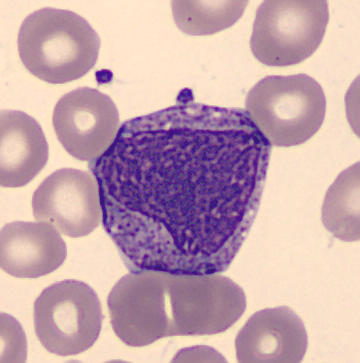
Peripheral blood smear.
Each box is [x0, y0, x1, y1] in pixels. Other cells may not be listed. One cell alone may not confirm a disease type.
Promyelocyte: [87, 93, 272, 276]